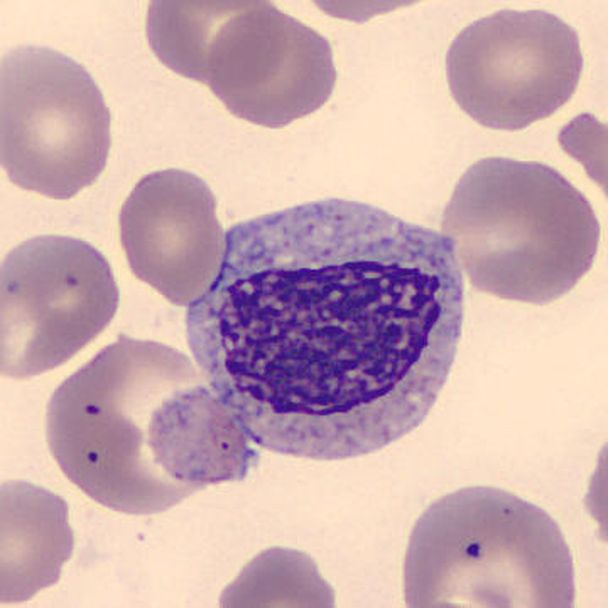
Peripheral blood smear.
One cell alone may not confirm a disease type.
Cell type: myelocyte.